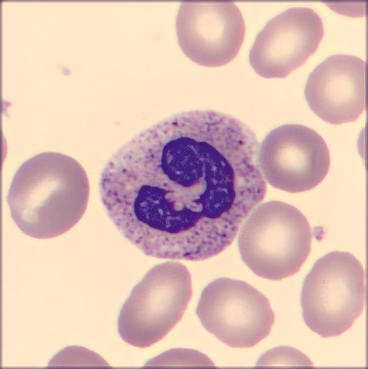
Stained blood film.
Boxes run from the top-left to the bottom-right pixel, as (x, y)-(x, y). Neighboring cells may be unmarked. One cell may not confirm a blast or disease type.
Neutrophil: (100, 106)-(264, 262)